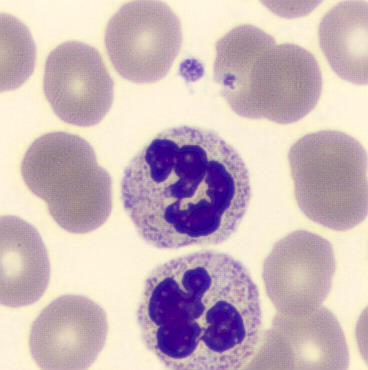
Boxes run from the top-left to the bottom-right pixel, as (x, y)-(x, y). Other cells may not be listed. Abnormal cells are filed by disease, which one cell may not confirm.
Peripheral blood smear.
Neutrophil: (120, 122)-(254, 253)
Neutrophil: (136, 247)-(263, 370)